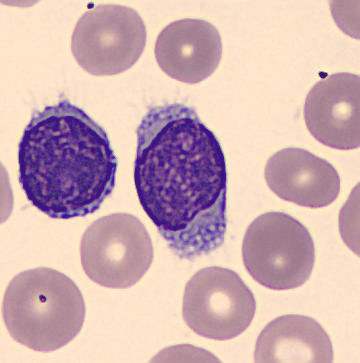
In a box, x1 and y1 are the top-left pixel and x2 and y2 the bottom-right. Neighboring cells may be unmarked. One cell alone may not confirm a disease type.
Peripheral blood smear.
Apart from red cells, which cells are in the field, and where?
Chronic lymphocytic leukemia cell: x1=16 y1=99 x2=117 y2=220
Chronic lymphocytic leukemia cell: x1=130 y1=102 x2=228 y2=260